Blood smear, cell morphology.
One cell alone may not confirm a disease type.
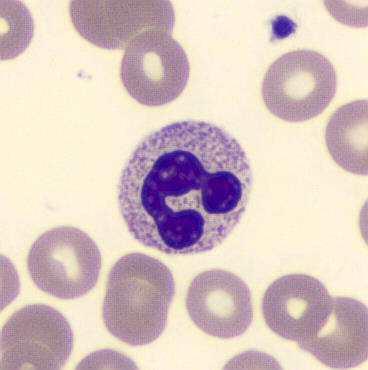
The cell is a neutrophil.